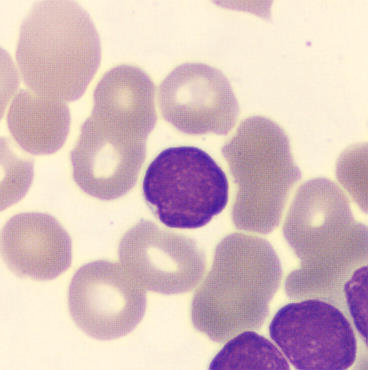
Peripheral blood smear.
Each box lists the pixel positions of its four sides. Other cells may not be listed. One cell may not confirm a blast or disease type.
Follicular lymphoma cell: left=142, top=143, right=229, bottom=228